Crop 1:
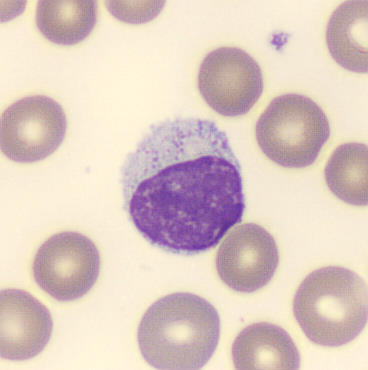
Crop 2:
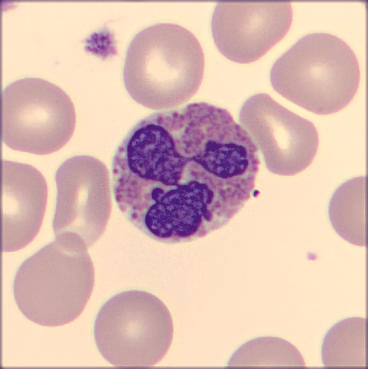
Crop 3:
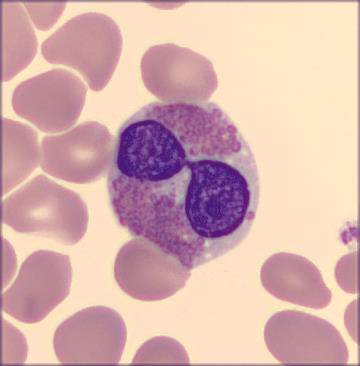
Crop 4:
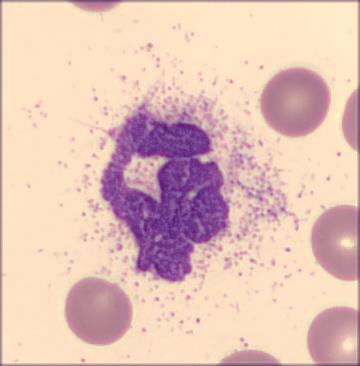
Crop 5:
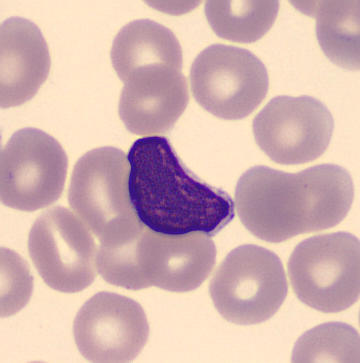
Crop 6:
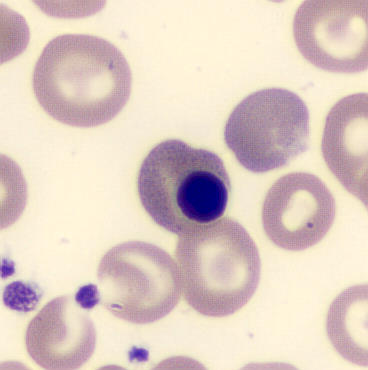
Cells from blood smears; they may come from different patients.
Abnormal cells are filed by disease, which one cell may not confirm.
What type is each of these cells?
Crop 1: large granular lymphocyte
Crop 2: eosinophil
Crop 3: eosinophil
Crop 4: lysed cell
Crop 5: chronic lymphocytic leukemia cell
Crop 6: erythroblast